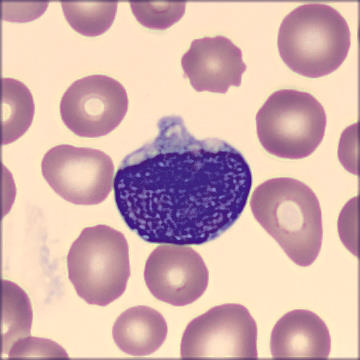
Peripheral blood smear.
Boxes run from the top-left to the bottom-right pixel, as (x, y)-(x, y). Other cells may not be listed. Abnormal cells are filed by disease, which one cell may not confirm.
(112, 118)-(253, 249): lymphoblast